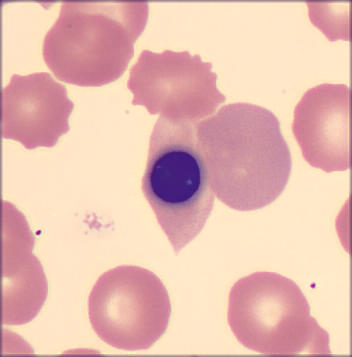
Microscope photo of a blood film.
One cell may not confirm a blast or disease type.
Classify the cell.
This is an erythroblast.